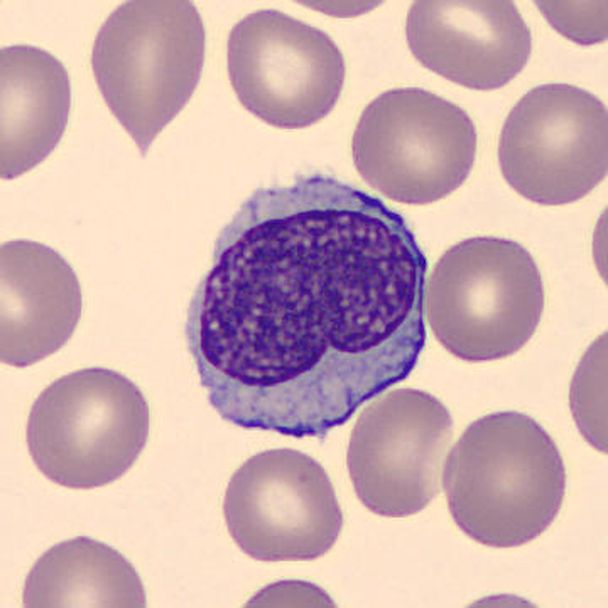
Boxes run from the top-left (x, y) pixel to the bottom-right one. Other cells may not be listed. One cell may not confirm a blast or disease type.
Stained blood film.
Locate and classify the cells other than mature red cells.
Marginal zone lymphoma cell: (184, 173) to (431, 441)